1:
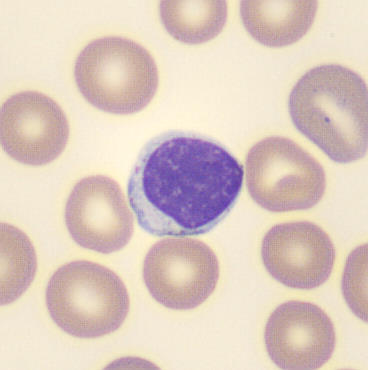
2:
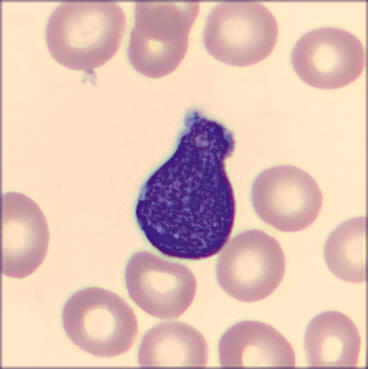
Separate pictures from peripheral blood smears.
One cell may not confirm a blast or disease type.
1: chronic lymphocytic leukemia cell
2: lymphoblast